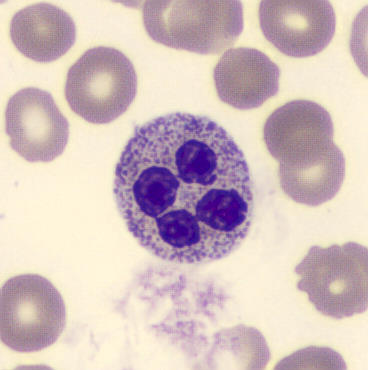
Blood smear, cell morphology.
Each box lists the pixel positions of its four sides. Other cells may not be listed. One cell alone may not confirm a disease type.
left=111, top=109, right=258, bottom=268: neutrophil